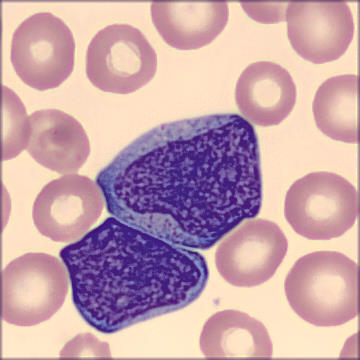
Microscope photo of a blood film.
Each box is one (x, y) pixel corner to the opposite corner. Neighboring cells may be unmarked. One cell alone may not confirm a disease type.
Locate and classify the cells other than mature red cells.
Undifferentiated blast: (60, 215) to (208, 333)
Undifferentiated blast: (95, 113) to (262, 252)